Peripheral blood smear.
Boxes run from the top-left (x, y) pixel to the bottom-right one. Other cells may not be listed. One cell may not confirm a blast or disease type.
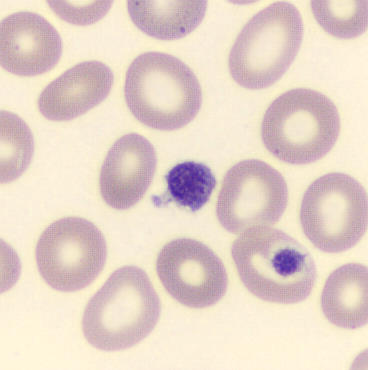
Giant platelet: (150, 154) to (220, 219)